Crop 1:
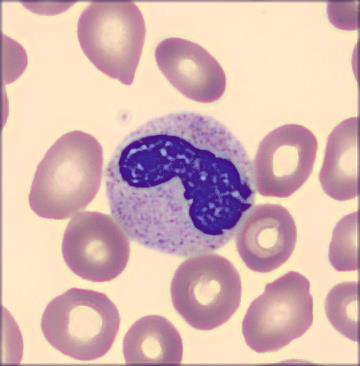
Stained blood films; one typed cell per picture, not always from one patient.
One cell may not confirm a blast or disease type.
Neutrophil.
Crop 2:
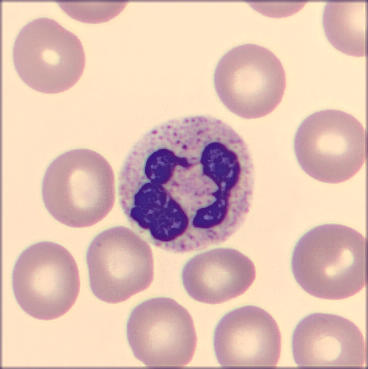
Neutrophil.
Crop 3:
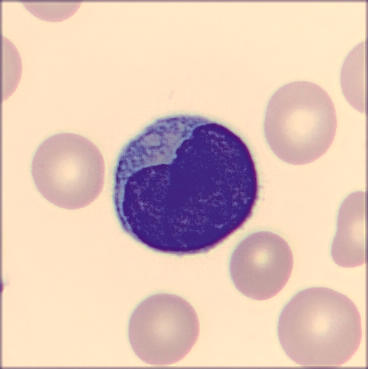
Sézary cell.
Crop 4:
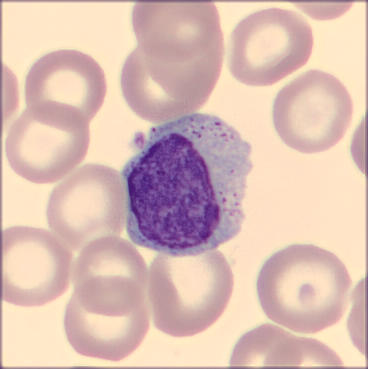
Large granular lymphocyte.